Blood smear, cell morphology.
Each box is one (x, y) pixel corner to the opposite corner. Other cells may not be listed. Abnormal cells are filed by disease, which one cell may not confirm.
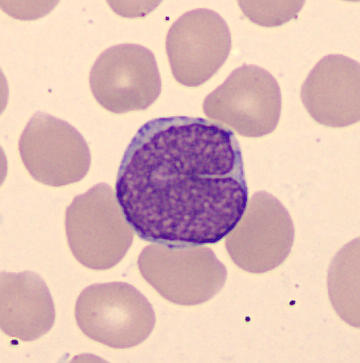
(113, 113) to (249, 247): mantle cell lymphoma cell